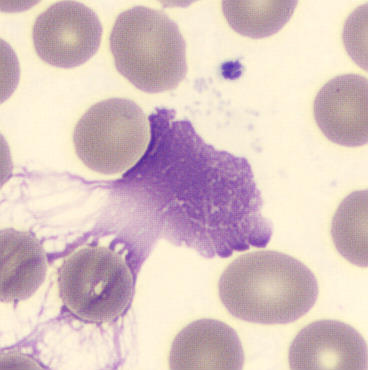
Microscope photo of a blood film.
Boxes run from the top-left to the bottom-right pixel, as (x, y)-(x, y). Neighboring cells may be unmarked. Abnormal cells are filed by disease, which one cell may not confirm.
Lysed cell: (126, 112)-(267, 259)